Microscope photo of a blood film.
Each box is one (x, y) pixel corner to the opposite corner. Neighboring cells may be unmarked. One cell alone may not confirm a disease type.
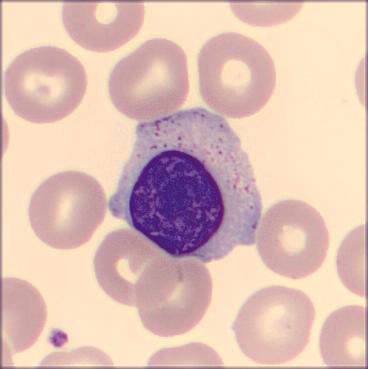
Large granular lymphocyte: (111, 108) to (261, 264)